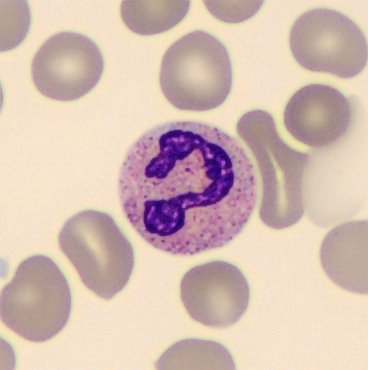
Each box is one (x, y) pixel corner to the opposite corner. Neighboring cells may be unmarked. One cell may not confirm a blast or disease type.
Peripheral blood smear.
(116, 117) to (259, 260): neutrophil